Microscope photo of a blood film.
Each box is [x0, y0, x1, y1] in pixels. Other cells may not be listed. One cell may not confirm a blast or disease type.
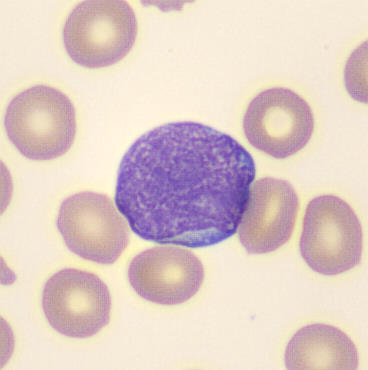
[112, 117, 258, 249]: undifferentiated blast